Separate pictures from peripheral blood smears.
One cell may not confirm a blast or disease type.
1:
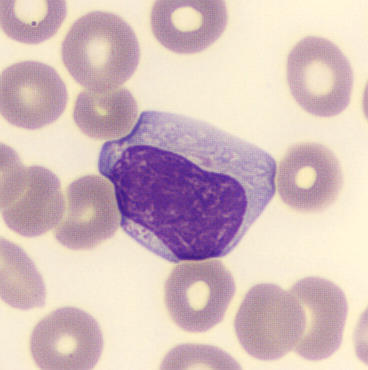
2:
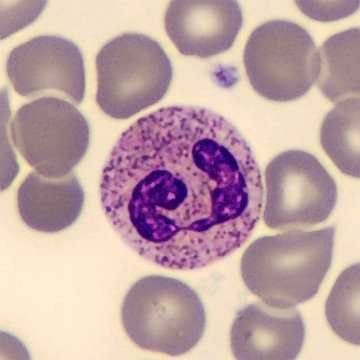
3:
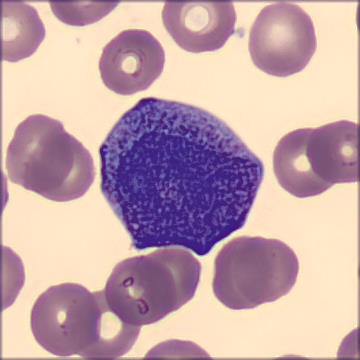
1: hyperbasophilic/activated lymphocyte
2: neutrophil
3: acute promyelocytic leukemia (AML-M3) cell